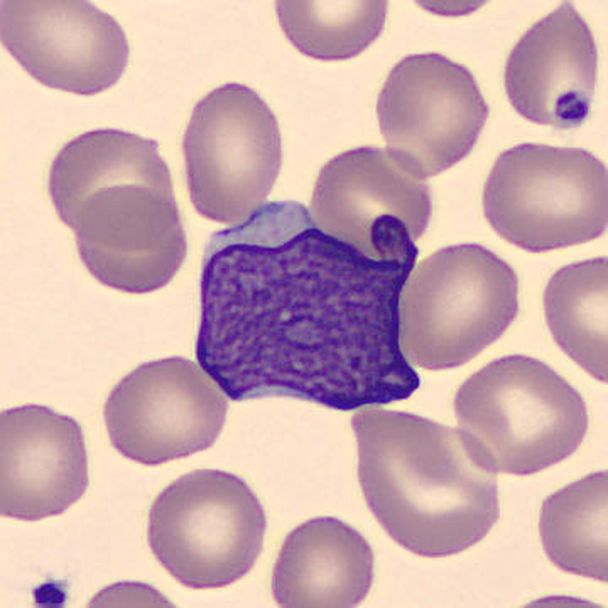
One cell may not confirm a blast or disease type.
Microscope photo of a blood film.
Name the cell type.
This is a myeloblast.